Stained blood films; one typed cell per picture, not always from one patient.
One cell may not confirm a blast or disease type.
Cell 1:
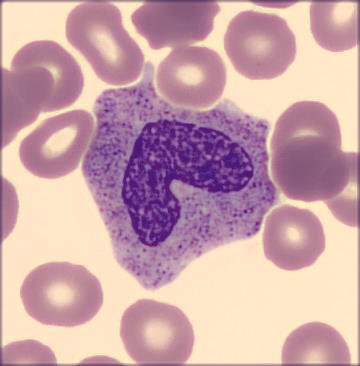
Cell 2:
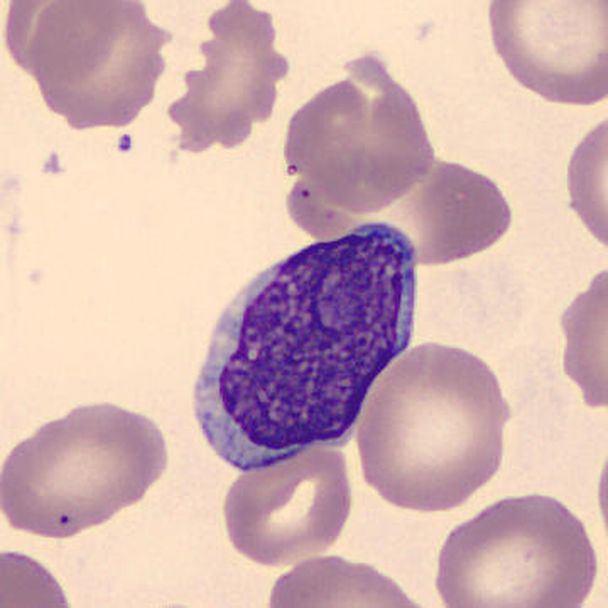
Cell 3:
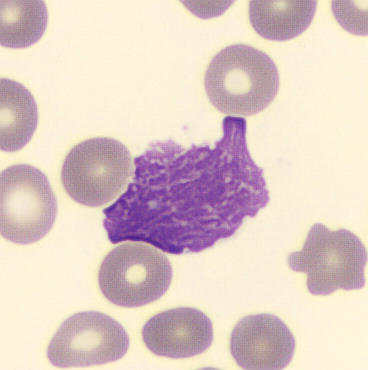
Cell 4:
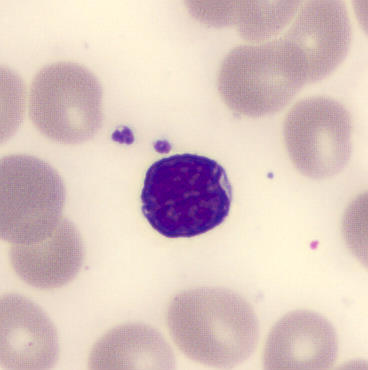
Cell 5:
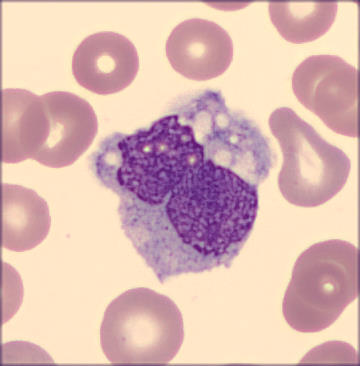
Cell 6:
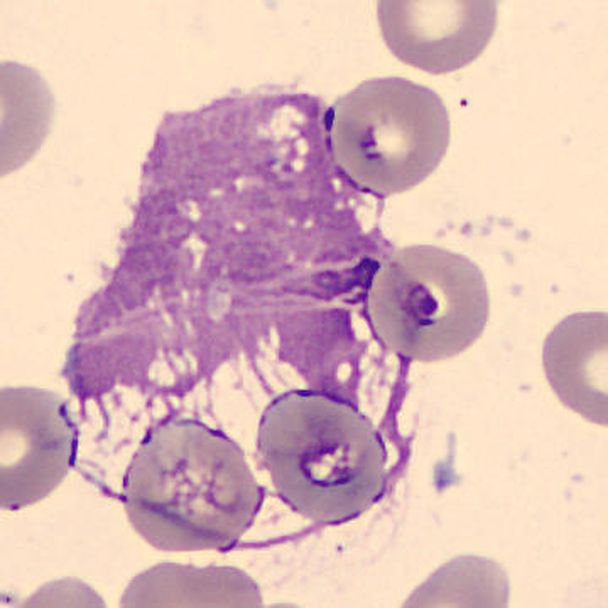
Cell 1: metamyelocyte
Cell 2: myeloblast
Cell 3: lysed cell
Cell 4: follicular lymphoma cell
Cell 5: monocyte
Cell 6: lysed cell